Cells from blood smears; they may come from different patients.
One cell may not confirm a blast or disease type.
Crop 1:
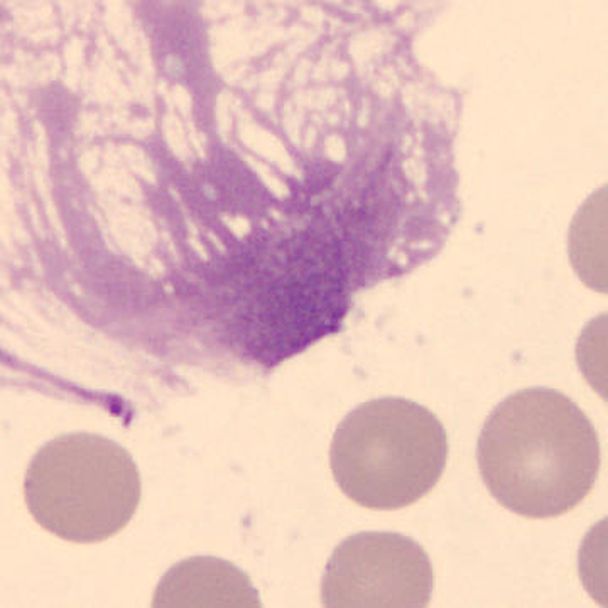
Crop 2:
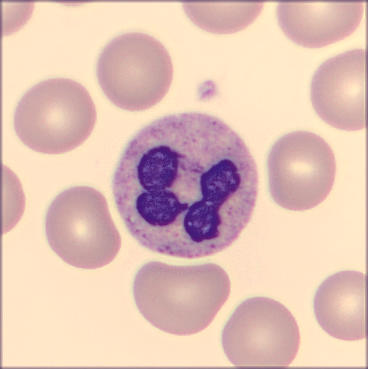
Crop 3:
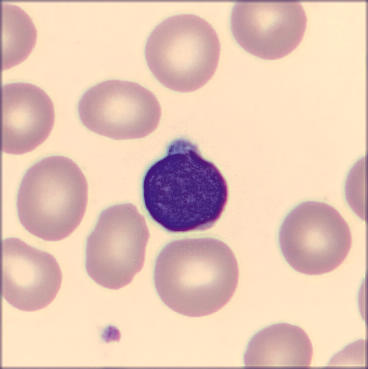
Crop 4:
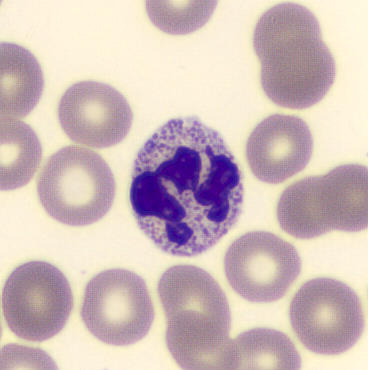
Crop 1: lysed cell
Crop 2: neutrophil
Crop 3: follicular lymphoma cell
Crop 4: neutrophil